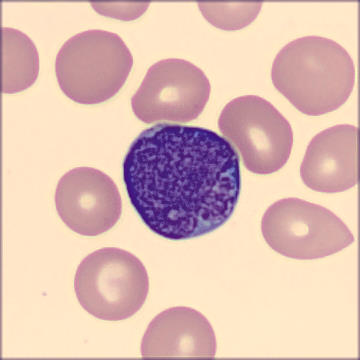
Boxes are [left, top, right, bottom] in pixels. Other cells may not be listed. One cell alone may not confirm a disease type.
Microscope photo of a blood film.
Undifferentiated blast: [120, 121, 243, 241]